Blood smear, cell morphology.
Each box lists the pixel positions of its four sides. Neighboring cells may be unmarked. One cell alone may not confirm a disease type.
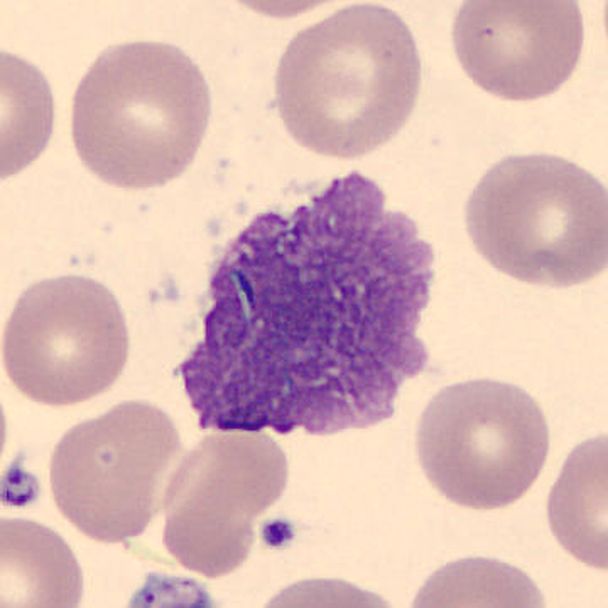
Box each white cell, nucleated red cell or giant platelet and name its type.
Lysed cell: left=178, top=174, right=436, bottom=439